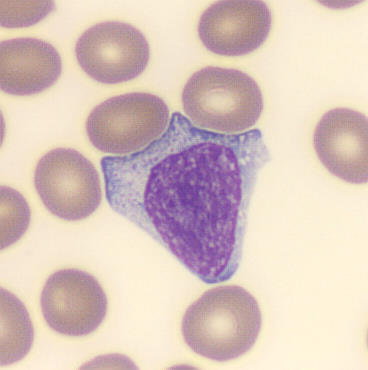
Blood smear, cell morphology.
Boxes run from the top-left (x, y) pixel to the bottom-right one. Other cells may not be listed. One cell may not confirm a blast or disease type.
(97, 109) to (270, 287): hyperbasophilic/activated lymphocyte